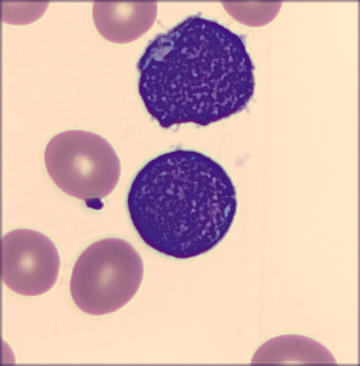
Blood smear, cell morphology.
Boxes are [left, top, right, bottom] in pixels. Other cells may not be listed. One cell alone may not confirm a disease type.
Lymphoblast: [125, 146, 238, 259]
Lymphoblast: [136, 13, 255, 130]